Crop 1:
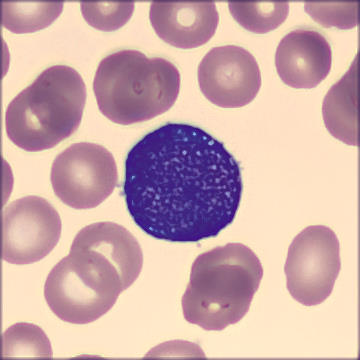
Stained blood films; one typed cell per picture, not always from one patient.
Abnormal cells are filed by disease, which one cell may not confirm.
Lymphoblast.
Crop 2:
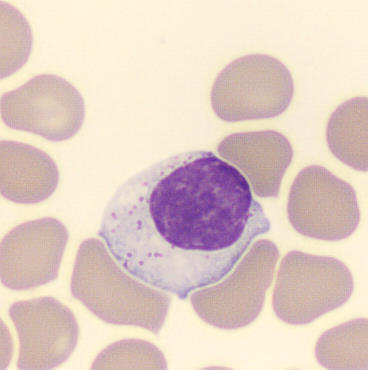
Large granular lymphocyte.
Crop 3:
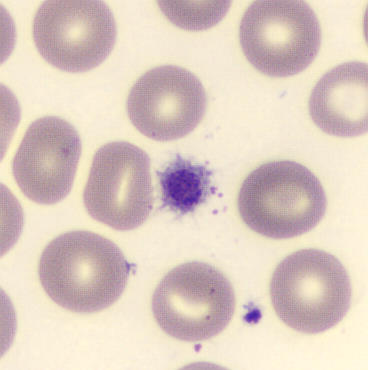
Giant platelet.